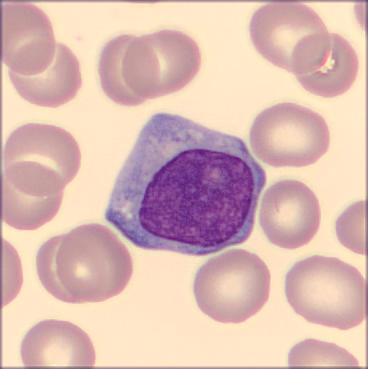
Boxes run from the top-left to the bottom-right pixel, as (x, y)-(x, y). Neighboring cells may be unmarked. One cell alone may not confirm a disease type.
Stained blood film.
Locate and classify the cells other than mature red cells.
Hyperbasophilic/activated lymphocyte: (104, 111)-(266, 259)